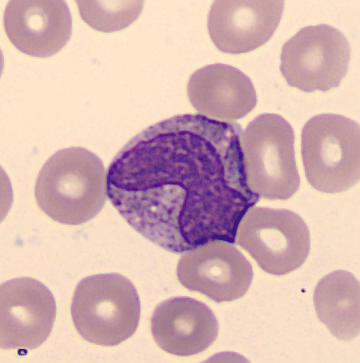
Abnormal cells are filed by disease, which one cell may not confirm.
Peripheral blood smear.
Classified as a metamyelocyte.